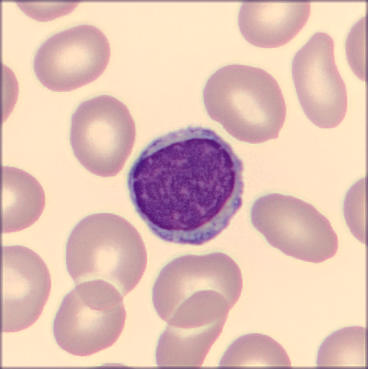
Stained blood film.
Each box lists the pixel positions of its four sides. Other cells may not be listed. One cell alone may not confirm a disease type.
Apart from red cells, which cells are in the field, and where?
Lymphocyte: left=127, top=123, right=245, bottom=247